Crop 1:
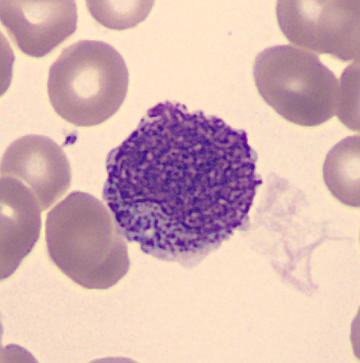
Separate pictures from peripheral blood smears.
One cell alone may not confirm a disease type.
Promyelocyte.
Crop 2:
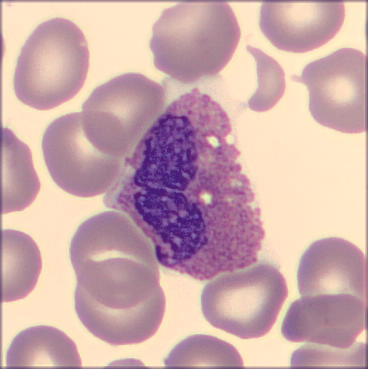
Eosinophil.
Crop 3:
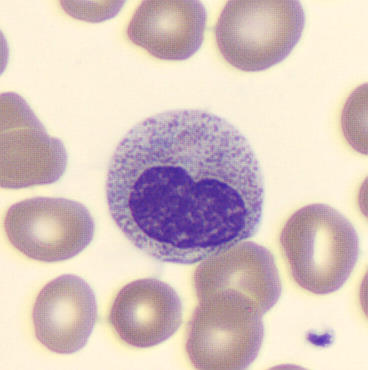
Metamyelocyte.
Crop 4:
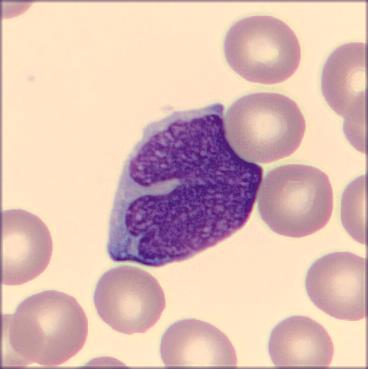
Lymphoblast.
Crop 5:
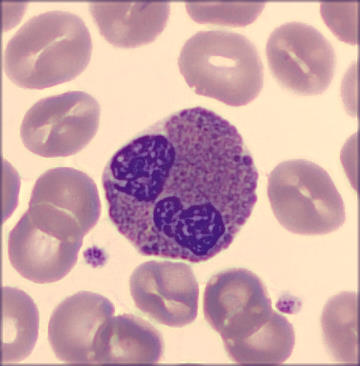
Eosinophil.
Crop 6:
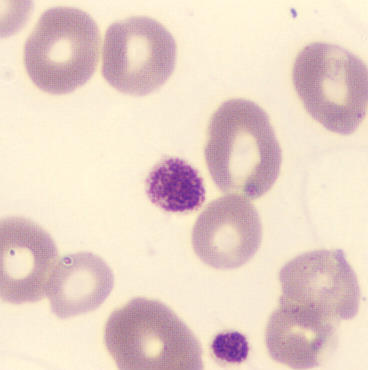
Giant platelet.
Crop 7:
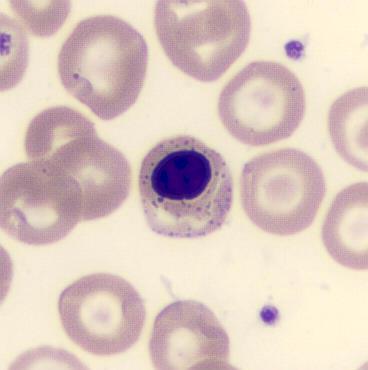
Erythroblast.
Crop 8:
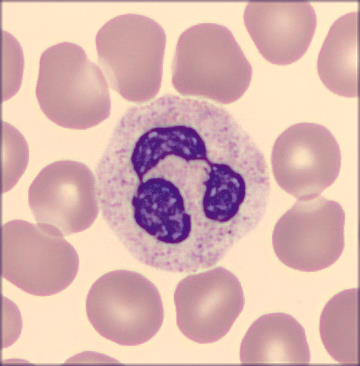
Neutrophil.